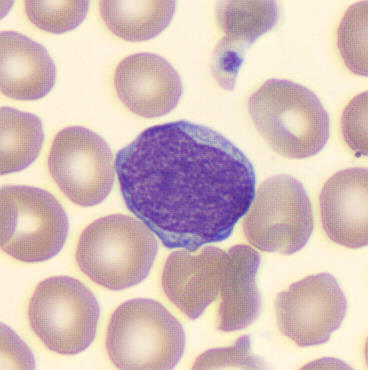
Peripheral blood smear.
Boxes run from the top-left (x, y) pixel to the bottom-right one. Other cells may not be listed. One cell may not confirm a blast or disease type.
Mantle cell lymphoma cell: (113, 116) to (258, 252)